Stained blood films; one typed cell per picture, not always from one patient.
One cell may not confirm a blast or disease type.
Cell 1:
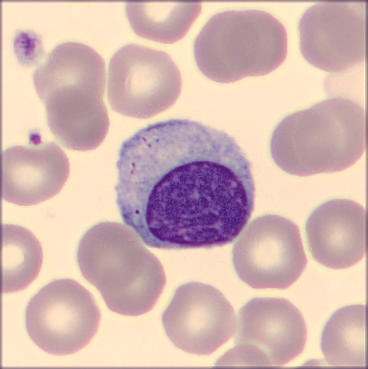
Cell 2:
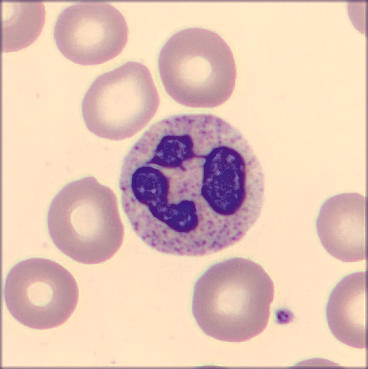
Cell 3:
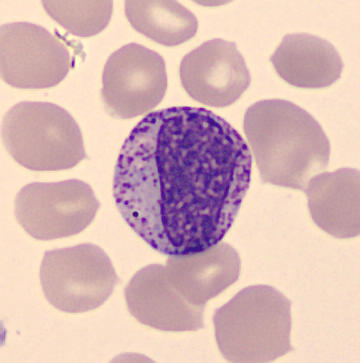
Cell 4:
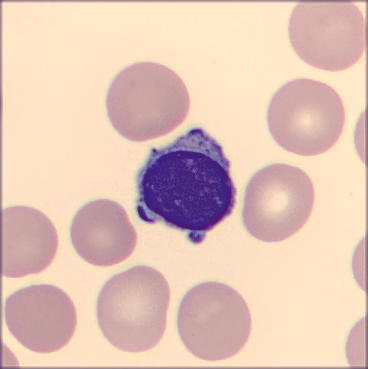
Cell 1: large granular lymphocyte
Cell 2: neutrophil
Cell 3: myelocyte
Cell 4: lymphocyte